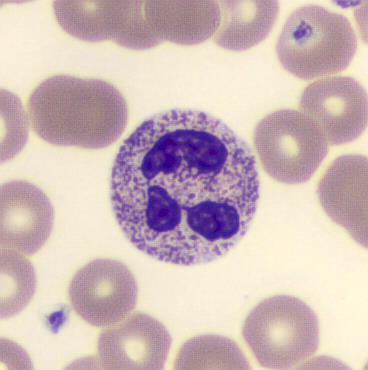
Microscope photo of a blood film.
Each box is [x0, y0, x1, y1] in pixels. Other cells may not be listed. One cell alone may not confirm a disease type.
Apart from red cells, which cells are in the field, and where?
Neutrophil: [106, 106, 263, 268]